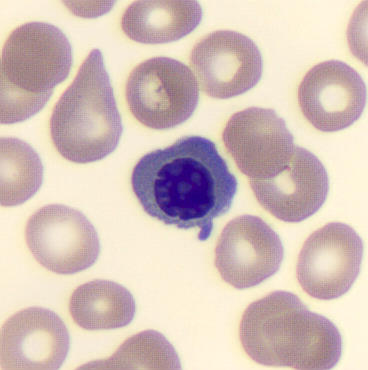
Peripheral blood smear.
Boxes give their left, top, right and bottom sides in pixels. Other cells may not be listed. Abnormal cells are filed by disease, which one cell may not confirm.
Erythroblast: left=129, top=133, right=239, bottom=238